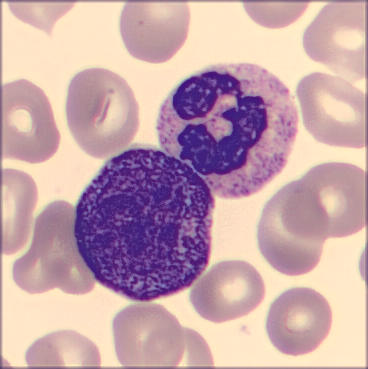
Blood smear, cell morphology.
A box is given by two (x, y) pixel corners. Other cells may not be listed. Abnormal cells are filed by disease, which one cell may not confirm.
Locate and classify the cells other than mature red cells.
Myelocyte: (72, 144)-(214, 303)
Neutrophil: (151, 53)-(294, 203)